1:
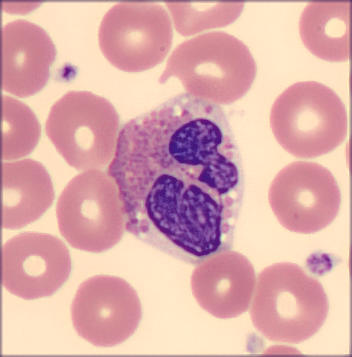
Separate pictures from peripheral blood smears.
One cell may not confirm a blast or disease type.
Eosinophil.
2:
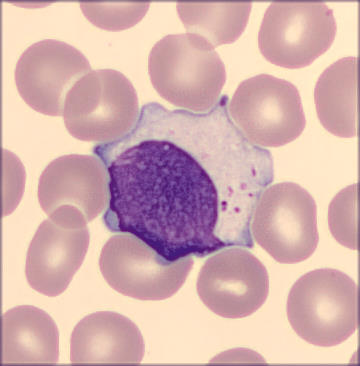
Large granular lymphocyte.
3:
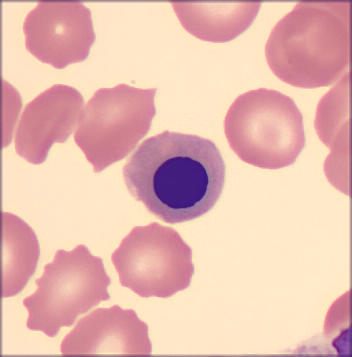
Erythroblast.
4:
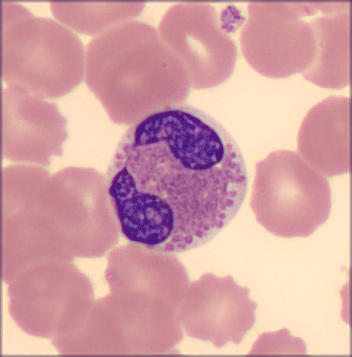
Eosinophil.